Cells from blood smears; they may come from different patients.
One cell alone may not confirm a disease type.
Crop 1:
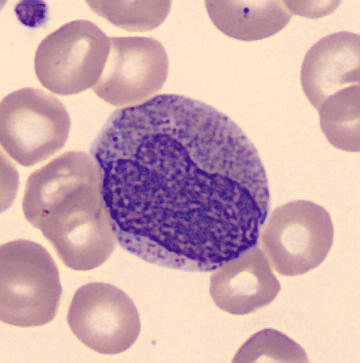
Myelocyte.
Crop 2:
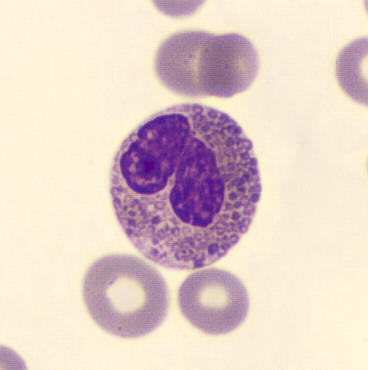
Eosinophil.
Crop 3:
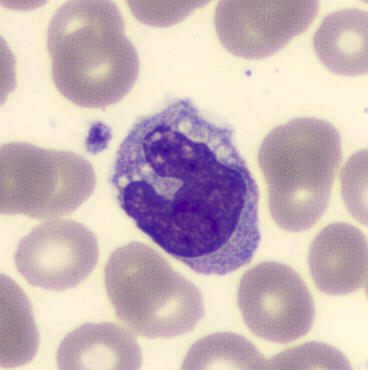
Monocyte.
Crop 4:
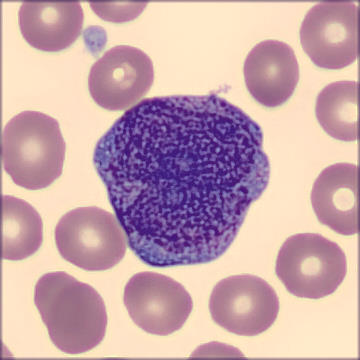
Acute promyelocytic leukemia (AML-M3) cell.